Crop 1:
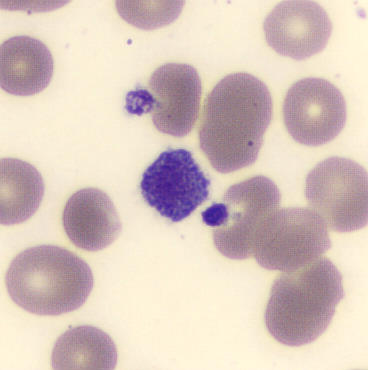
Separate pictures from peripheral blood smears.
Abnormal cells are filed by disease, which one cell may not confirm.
Giant platelet.
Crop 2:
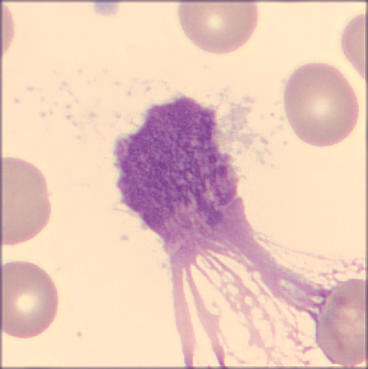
Lysed cell.
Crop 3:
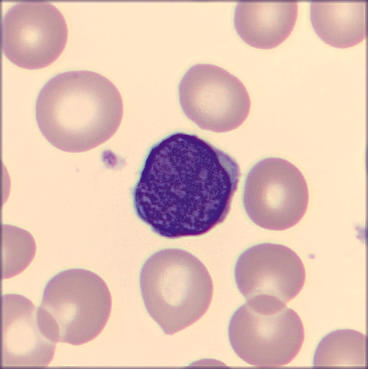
Sézary cell.
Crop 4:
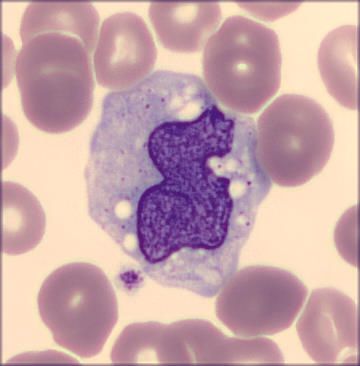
Monocyte.
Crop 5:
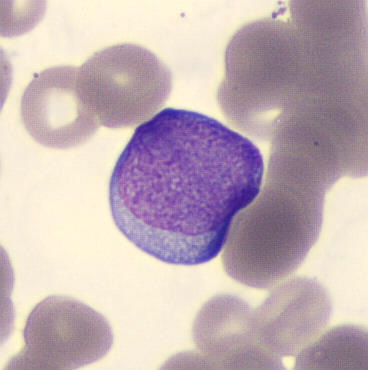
Monoblast.
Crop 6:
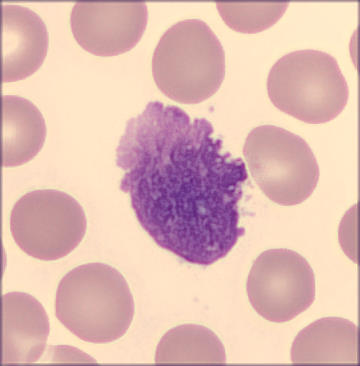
Lysed cell.